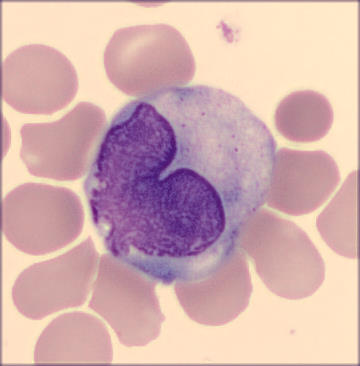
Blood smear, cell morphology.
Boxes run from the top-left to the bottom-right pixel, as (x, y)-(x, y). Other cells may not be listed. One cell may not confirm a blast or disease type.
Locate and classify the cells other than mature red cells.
Monocyte: (83, 84)-(271, 288)